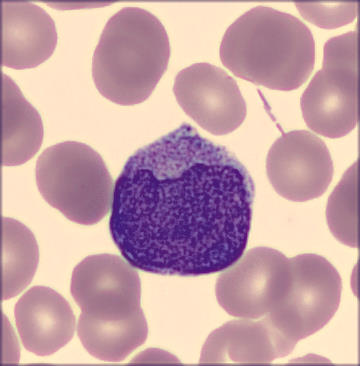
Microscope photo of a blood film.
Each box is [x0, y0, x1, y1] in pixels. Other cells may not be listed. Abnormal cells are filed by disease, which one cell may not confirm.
Acute promyelocytic leukemia (AML-M3) cell: [109, 123, 255, 277]